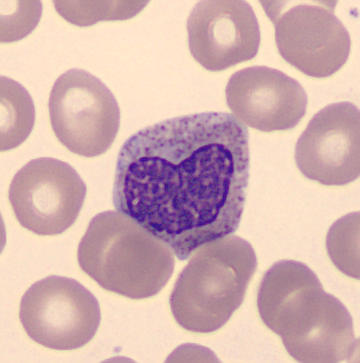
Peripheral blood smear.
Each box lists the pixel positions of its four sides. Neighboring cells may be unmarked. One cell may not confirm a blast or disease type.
Metamyelocyte: left=112, top=110, right=252, bottom=261